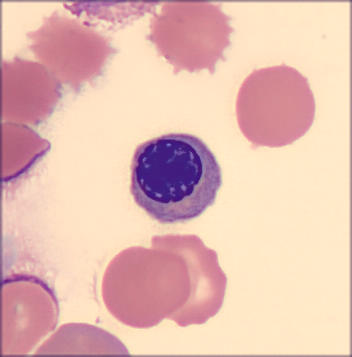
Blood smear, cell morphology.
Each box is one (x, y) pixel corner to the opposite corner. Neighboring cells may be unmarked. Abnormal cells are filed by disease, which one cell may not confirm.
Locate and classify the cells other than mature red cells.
Erythroblast: (128, 130) to (223, 224)